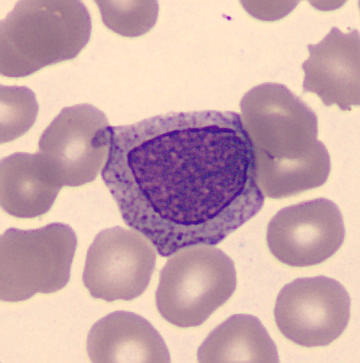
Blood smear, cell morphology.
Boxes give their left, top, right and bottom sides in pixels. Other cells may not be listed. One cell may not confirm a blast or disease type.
Myelocyte: left=99, top=107, right=265, bottom=257